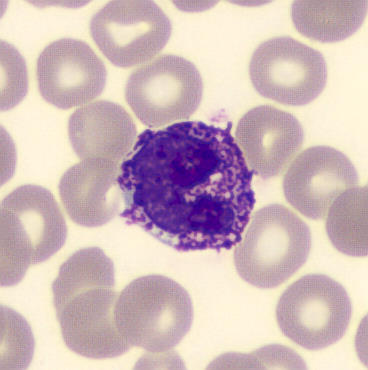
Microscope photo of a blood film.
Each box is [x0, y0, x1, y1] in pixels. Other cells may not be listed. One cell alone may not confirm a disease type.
Basophil: [116, 109, 257, 256]